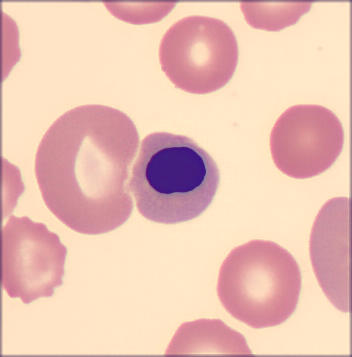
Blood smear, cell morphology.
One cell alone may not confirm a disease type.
This is an erythroblast.